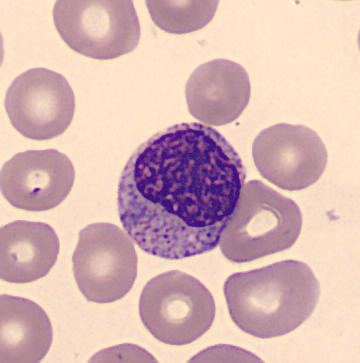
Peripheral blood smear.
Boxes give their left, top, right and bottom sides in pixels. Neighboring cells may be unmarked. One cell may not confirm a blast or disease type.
Myelocyte: left=114, top=120, right=246, bottom=260